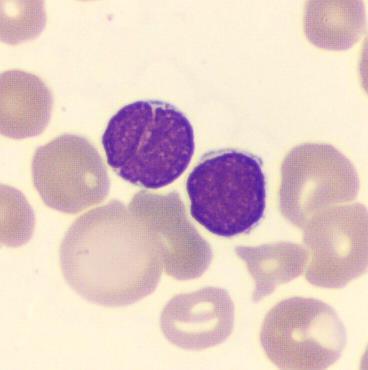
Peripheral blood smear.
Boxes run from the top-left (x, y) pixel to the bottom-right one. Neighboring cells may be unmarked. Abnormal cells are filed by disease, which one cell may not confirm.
Follicular lymphoma cell: (101, 95) to (197, 189)
Follicular lymphoma cell: (185, 145) to (270, 237)